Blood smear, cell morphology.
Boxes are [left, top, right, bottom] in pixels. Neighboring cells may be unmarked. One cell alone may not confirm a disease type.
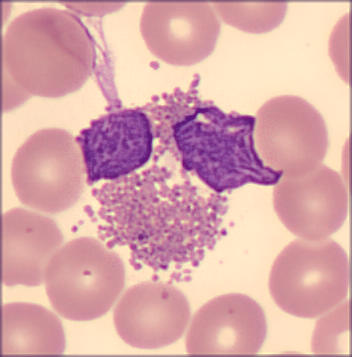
Eosinophil: [78, 83, 267, 281]